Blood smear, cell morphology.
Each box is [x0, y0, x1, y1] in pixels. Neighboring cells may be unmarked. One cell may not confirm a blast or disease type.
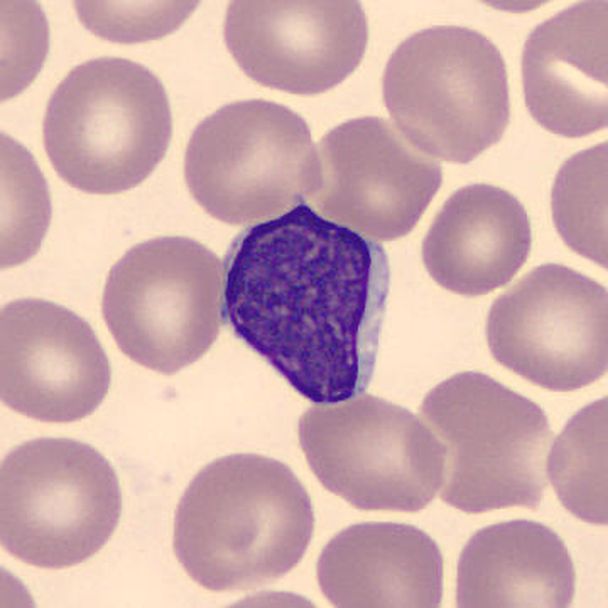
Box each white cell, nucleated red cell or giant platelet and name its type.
Chronic lymphocytic leukemia cell: [220, 201, 394, 404]